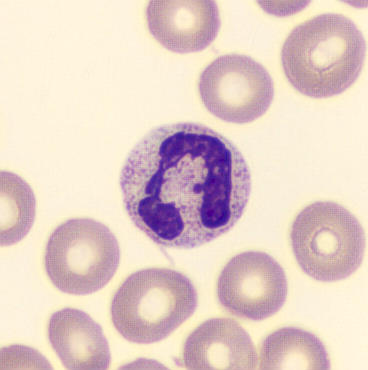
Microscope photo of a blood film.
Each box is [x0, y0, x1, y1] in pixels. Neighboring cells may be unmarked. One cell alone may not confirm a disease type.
Neutrophil: [118, 119, 254, 252]